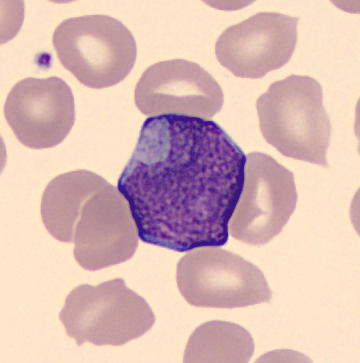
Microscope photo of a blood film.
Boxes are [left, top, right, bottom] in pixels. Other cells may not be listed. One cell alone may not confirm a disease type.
[117, 113, 248, 254]: myeloblast